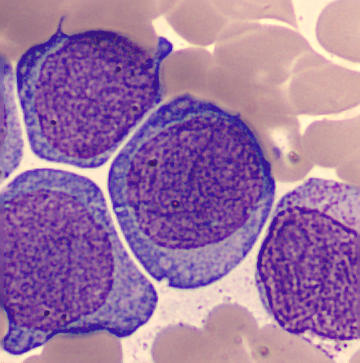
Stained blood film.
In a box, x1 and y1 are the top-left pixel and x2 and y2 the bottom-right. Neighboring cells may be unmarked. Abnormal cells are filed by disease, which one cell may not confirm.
4 cells are marked: monoblast (4).
x1=0 y1=28 x2=23 y2=210: monoblast
x1=0 y1=167 x2=154 y2=356: monoblast
x1=13 y1=0 x2=168 y2=170: monoblast
x1=107 y1=92 x2=276 y2=291: monoblast